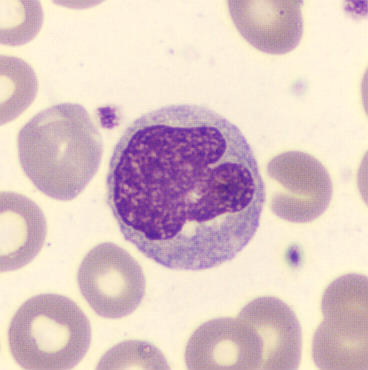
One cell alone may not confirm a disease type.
Microscope photo of a blood film.
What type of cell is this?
Monocyte.